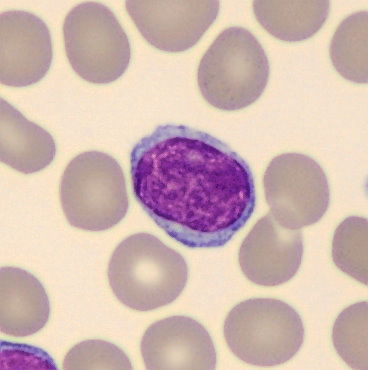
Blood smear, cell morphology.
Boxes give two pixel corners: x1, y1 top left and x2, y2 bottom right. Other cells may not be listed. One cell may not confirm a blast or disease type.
x1=0 y1=339 x2=66 y2=369: chronic lymphocytic leukemia cell
x1=128 y1=119 x2=259 y2=251: chronic lymphocytic leukemia cell